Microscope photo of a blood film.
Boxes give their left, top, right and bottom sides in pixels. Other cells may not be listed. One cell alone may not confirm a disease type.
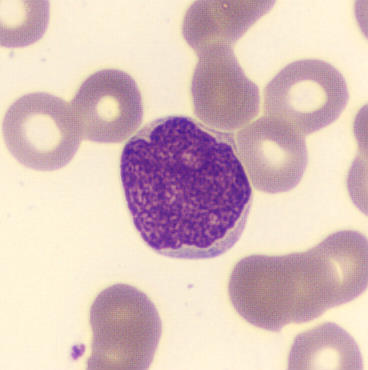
Myeloblast: left=115, top=114, right=255, bottom=263